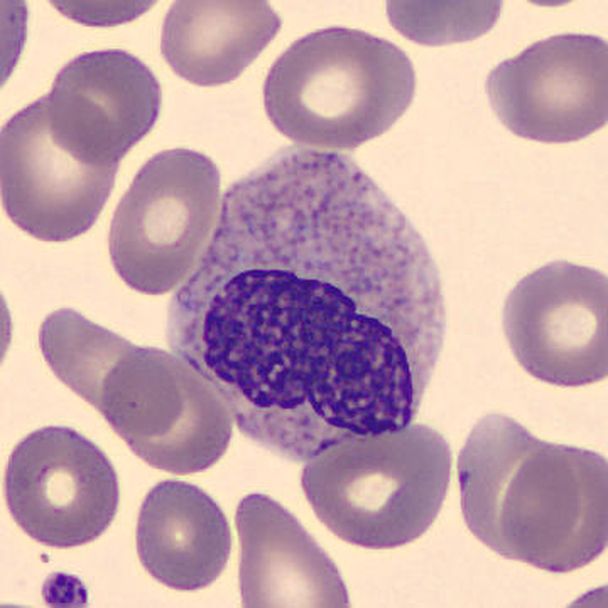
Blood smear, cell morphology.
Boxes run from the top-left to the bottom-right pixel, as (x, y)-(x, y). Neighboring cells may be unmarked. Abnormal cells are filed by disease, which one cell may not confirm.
(170, 145)-(447, 466): metamyelocyte